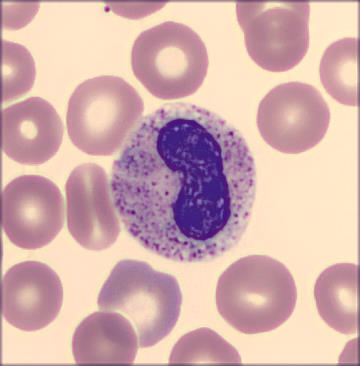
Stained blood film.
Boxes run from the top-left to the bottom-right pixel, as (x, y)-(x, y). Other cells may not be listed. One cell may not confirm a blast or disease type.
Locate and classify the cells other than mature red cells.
Metamyelocyte: (109, 101)-(257, 264)